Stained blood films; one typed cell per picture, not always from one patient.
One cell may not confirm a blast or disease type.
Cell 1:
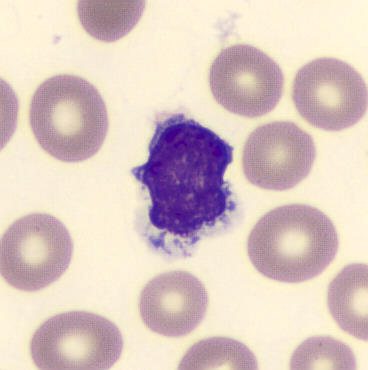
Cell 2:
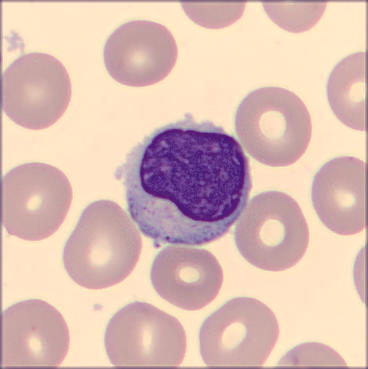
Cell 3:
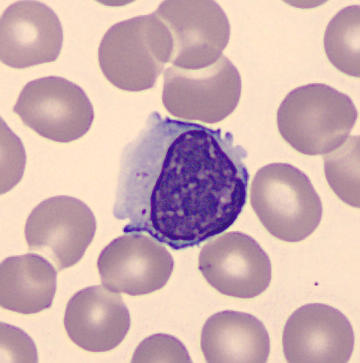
Cell 1: lymphocyte
Cell 2: chronic lymphocytic leukemia cell
Cell 3: large granular lymphocyte